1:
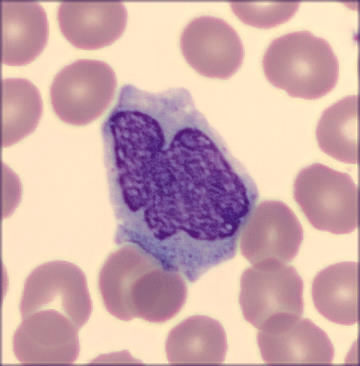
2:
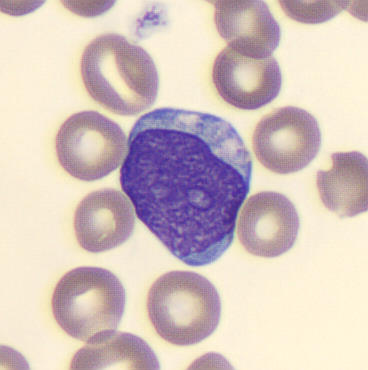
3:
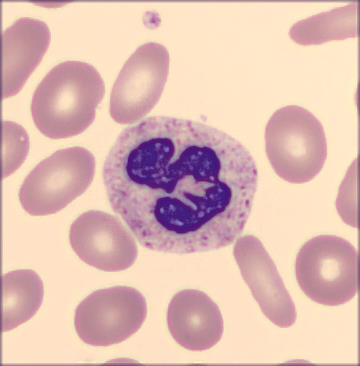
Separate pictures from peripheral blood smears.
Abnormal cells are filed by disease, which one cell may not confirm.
1: monocyte
2: myeloblast
3: neutrophil